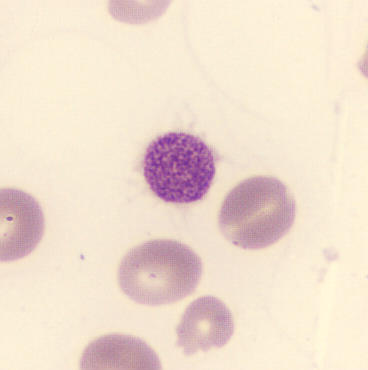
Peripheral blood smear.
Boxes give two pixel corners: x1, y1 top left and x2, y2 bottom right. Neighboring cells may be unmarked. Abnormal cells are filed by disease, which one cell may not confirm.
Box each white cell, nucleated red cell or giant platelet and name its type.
Giant platelet: x1=139 y1=131 x2=220 y2=206